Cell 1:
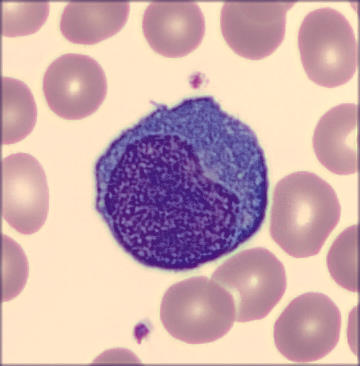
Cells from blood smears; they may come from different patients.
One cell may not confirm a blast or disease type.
Hyperbasophilic/activated lymphocyte.
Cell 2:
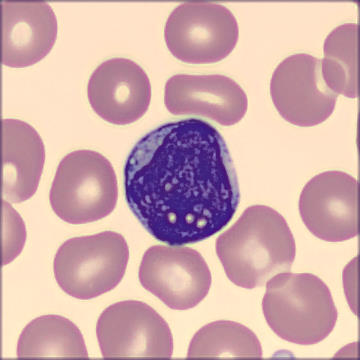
Chronic lymphocytic leukemia cell.